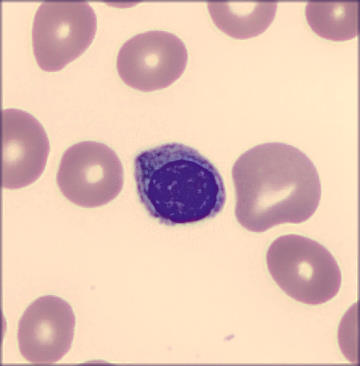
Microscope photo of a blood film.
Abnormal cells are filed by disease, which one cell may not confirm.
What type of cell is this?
Erythroblast.